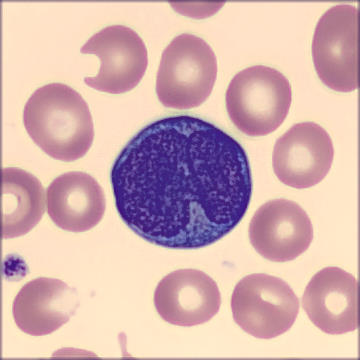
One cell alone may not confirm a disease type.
Stained blood film.
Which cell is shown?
Acute promyelocytic leukemia (AML-M3) cell.